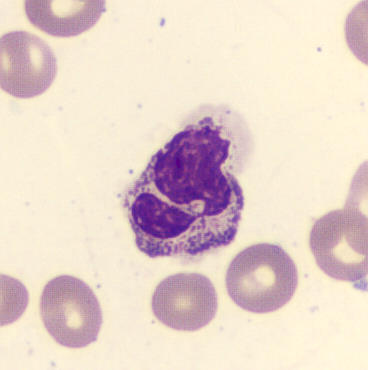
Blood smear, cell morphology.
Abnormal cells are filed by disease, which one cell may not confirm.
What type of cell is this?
Neutrophil.